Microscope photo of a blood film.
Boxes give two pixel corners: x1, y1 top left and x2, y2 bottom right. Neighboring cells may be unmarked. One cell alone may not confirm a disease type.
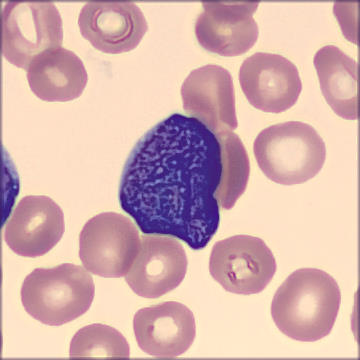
x1=117 y1=112 x2=230 y2=252: lymphoblast